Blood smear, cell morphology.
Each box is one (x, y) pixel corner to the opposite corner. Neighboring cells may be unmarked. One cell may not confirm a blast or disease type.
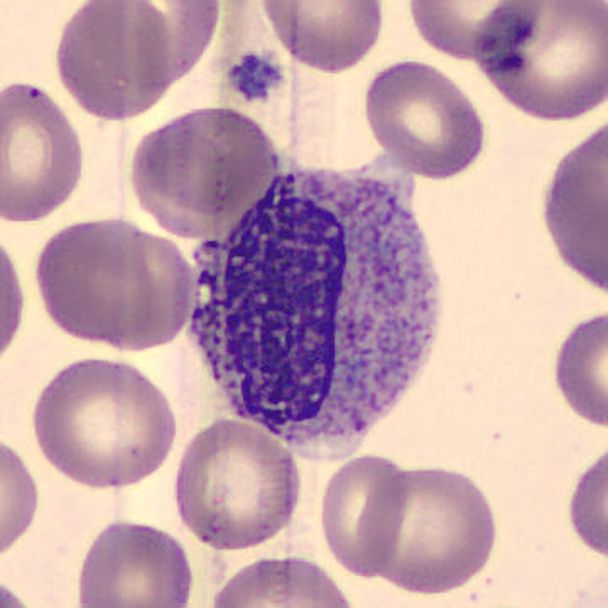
(186, 165) to (446, 462): myelocyte